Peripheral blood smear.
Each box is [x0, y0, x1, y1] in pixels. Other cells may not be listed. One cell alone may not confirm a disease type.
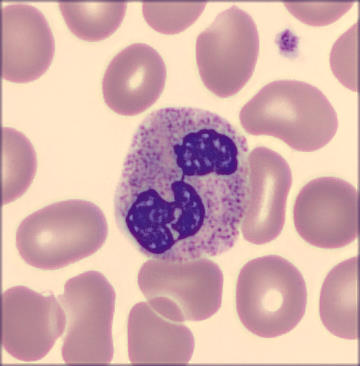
[112, 106, 252, 262]: neutrophil